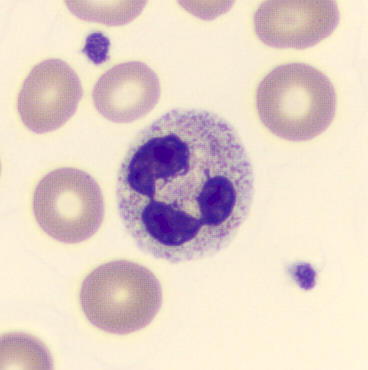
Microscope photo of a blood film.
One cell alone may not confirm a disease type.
This is a neutrophil.